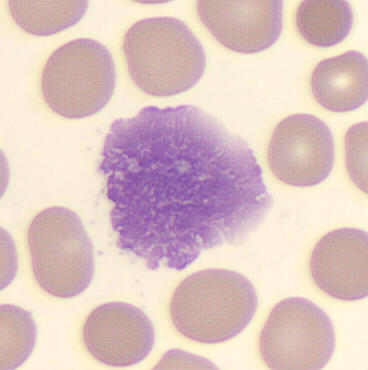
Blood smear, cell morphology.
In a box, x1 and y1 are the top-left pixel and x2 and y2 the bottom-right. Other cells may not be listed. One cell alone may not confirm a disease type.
x1=96 y1=102 x2=271 y2=272: lysed cell